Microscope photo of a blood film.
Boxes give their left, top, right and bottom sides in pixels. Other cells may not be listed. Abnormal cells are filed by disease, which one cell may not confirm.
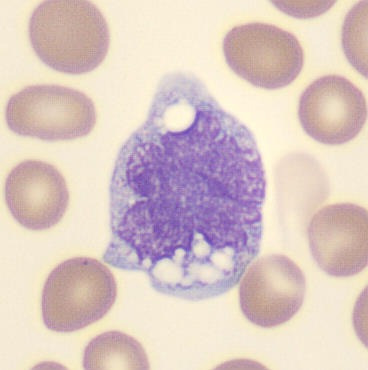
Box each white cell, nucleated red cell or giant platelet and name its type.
Monocyte: left=92, top=64, right=273, bottom=309